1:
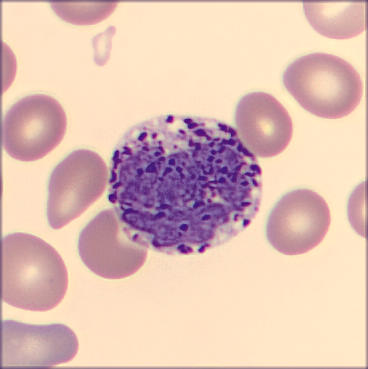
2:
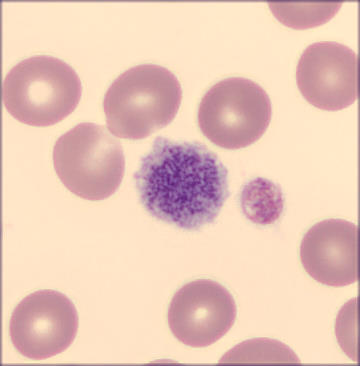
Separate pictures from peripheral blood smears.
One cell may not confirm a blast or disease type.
1: basophil
2: giant platelet